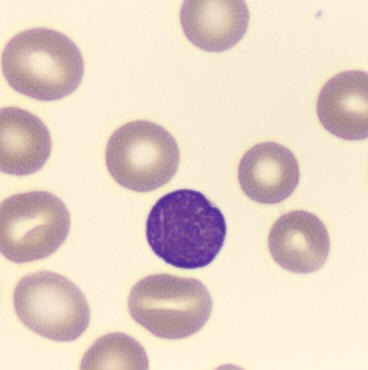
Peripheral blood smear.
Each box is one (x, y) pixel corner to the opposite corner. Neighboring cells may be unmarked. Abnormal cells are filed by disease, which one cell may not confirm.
Follicular lymphoma cell: (144, 187) to (228, 269)